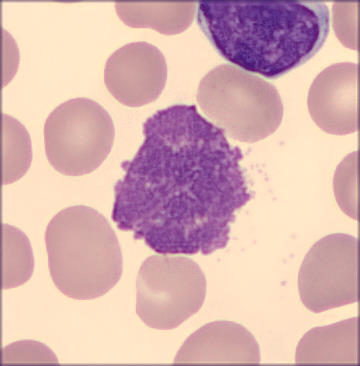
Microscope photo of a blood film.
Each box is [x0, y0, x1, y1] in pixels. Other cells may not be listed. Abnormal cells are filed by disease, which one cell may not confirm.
Lysed cell: [109, 103, 249, 256]